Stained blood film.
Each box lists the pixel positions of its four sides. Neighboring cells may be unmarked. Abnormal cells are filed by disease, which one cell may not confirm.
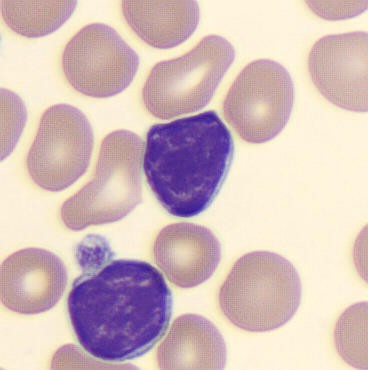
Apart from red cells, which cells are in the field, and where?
Chronic lymphocytic leukemia cell: left=68, top=253, right=172, bottom=360
Chronic lymphocytic leukemia cell: left=142, top=106, right=236, bottom=218